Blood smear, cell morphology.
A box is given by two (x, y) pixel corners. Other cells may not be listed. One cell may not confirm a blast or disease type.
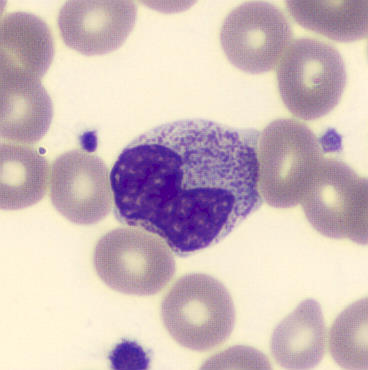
Metamyelocyte: (107, 115)-(263, 259)